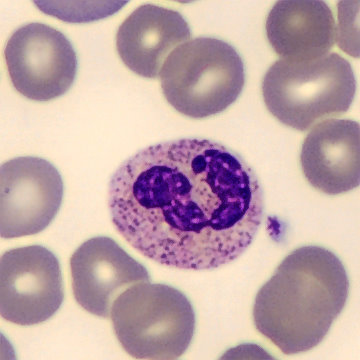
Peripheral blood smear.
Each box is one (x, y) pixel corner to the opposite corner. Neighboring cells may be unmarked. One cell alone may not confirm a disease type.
(104, 133) to (266, 273): neutrophil